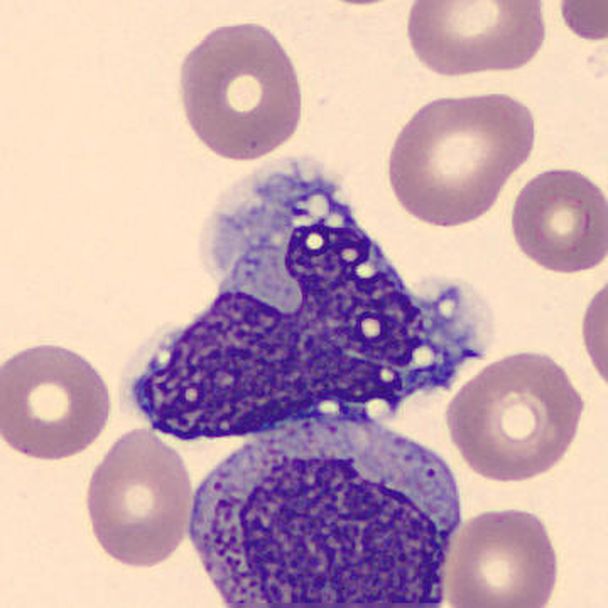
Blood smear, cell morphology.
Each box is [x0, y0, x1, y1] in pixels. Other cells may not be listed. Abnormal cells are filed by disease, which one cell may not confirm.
Monocyte: [143, 158, 492, 570]